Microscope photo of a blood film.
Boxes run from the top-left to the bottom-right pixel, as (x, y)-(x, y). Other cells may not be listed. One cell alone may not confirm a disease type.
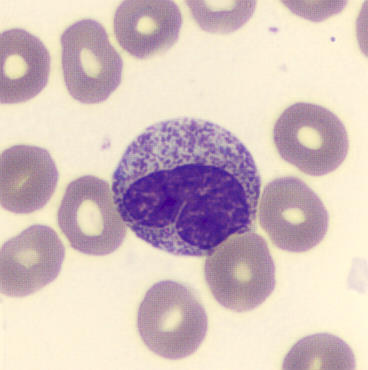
Metamyelocyte: (109, 115)-(264, 261)